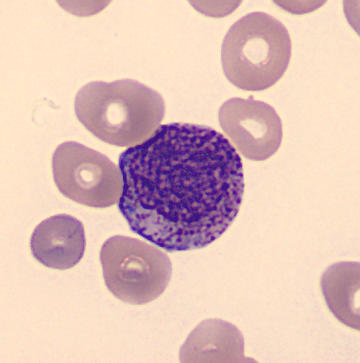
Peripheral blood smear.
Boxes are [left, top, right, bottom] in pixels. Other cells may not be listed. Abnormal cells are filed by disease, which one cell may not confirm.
Myelocyte: [114, 120, 246, 254]